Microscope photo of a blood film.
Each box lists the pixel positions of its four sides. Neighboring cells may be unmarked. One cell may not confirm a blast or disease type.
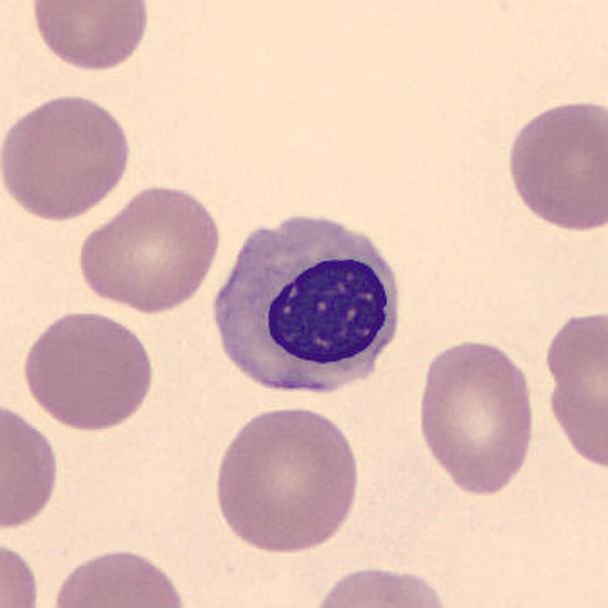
Erythroblast: left=214, top=215, right=400, bottom=396